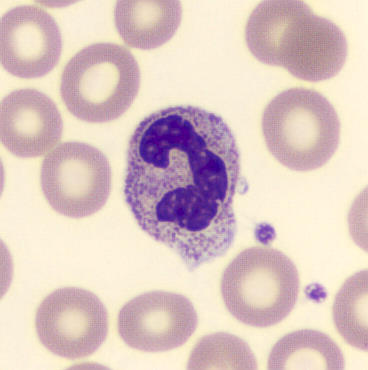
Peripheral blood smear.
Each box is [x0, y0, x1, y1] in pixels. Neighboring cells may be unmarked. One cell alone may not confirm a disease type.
Neutrophil: [120, 102, 242, 270]